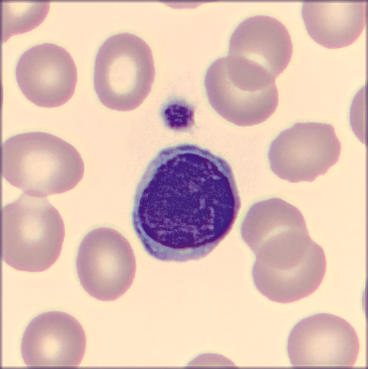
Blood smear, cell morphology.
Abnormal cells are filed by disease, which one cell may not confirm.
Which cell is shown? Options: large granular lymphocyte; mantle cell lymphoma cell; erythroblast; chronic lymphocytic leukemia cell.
Chronic lymphocytic leukemia cell.